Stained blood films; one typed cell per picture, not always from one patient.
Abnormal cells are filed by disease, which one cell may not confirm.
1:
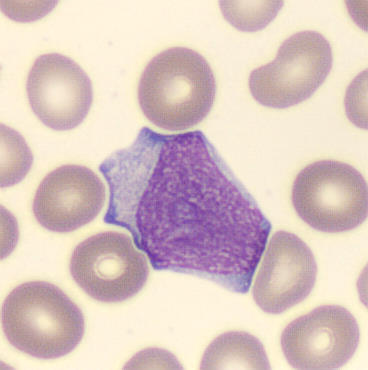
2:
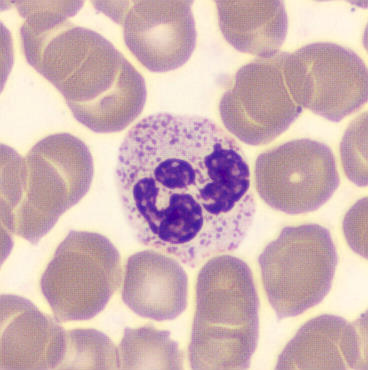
1: undifferentiated blast
2: neutrophil